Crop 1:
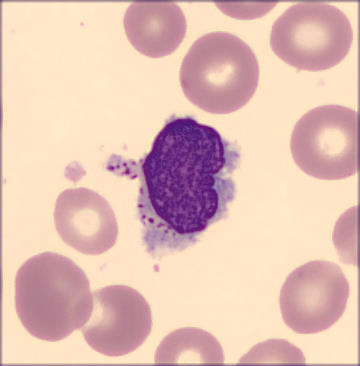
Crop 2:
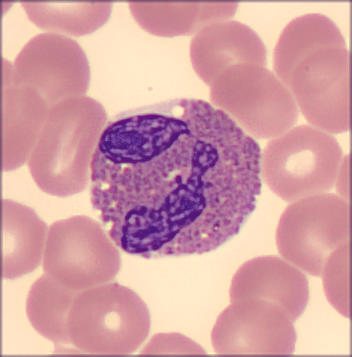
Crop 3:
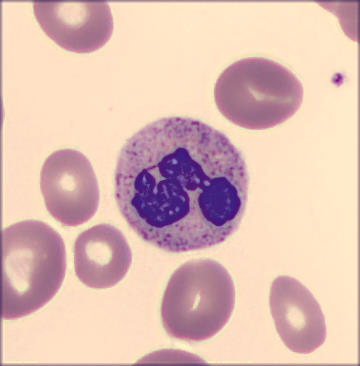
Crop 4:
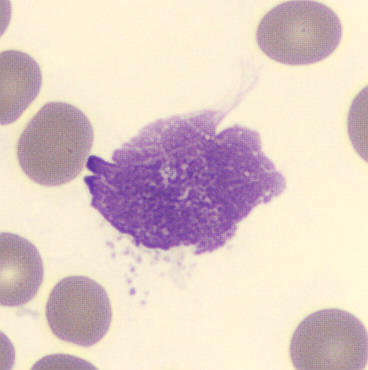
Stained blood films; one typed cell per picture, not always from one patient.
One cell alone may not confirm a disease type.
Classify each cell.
Crop 1: large granular lymphocyte
Crop 2: eosinophil
Crop 3: neutrophil
Crop 4: lysed cell